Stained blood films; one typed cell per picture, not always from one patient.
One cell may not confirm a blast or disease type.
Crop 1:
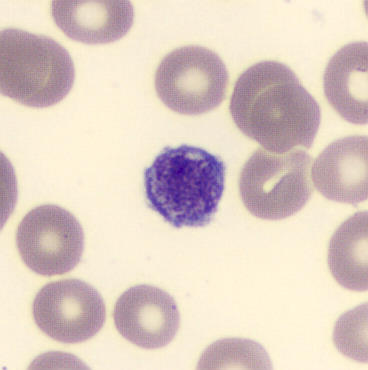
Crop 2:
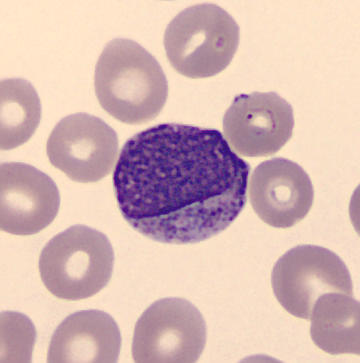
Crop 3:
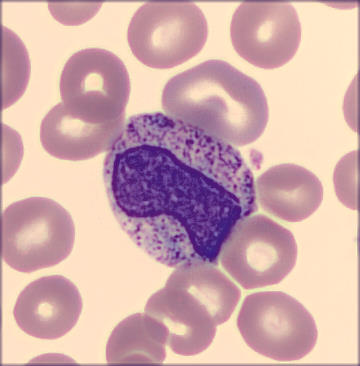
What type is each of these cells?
Crop 1: giant platelet
Crop 2: myelocyte
Crop 3: metamyelocyte